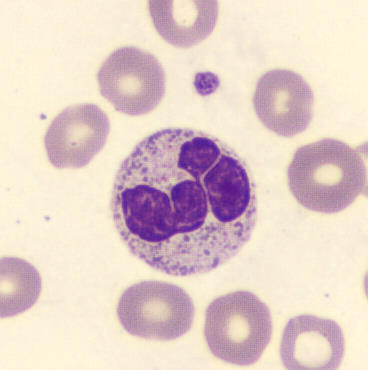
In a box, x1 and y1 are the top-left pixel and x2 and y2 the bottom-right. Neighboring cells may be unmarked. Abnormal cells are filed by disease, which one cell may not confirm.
Blood smear, cell morphology.
Neutrophil: x1=108 y1=122 x2=259 y2=279